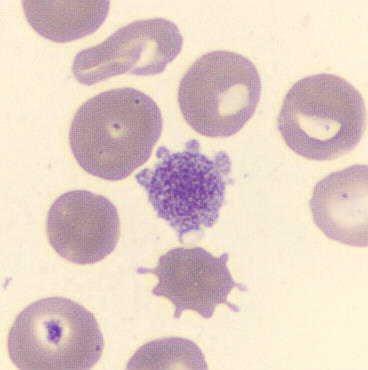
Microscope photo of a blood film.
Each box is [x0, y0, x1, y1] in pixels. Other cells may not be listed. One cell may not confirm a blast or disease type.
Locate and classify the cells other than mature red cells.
Giant platelet: [137, 136, 235, 244]